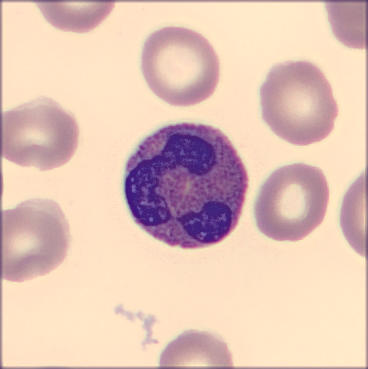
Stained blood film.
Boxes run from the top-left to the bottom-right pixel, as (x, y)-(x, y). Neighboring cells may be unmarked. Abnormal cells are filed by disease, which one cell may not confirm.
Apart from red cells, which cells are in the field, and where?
Eosinophil: (120, 120)-(248, 250)